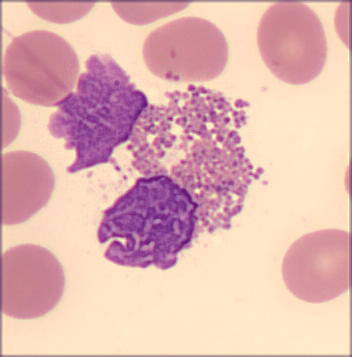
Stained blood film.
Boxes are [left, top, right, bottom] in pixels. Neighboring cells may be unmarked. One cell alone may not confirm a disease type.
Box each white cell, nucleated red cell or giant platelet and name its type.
Eosinophil: [68, 74, 253, 271]